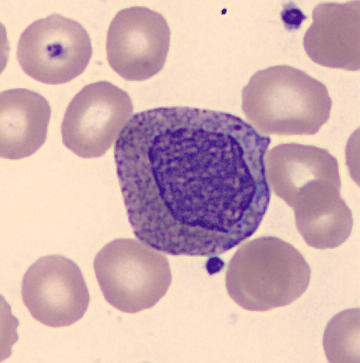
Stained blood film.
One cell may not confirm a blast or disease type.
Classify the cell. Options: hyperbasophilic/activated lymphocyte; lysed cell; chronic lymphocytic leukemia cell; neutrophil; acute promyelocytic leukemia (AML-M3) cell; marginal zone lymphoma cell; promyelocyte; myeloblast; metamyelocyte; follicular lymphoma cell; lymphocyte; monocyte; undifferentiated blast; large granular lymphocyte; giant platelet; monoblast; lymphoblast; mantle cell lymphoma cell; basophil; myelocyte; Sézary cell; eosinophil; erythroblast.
The cell is a myelocyte.